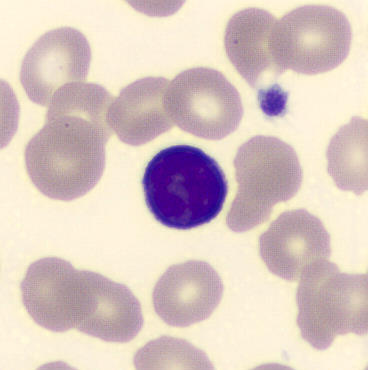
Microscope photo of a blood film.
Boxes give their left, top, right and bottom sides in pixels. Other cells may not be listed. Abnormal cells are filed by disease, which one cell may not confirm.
Chronic lymphocytic leukemia cell: left=139, top=141, right=229, bottom=230